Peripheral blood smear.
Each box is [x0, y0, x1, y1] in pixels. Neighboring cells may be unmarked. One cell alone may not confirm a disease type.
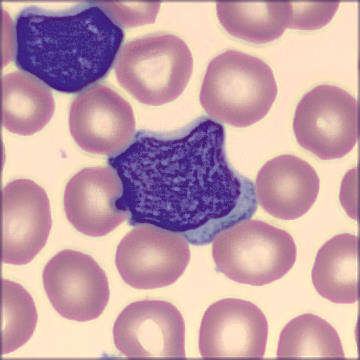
[11, 2, 125, 93]: chronic lymphocytic leukemia cell
[107, 115, 255, 246]: chronic lymphocytic leukemia cell